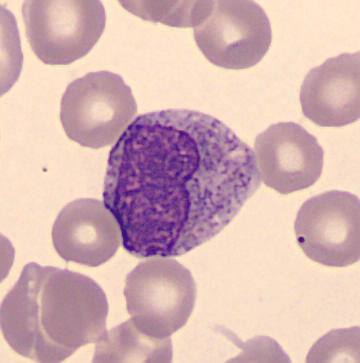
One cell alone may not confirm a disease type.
Blood smear, cell morphology.
Cell type: metamyelocyte.